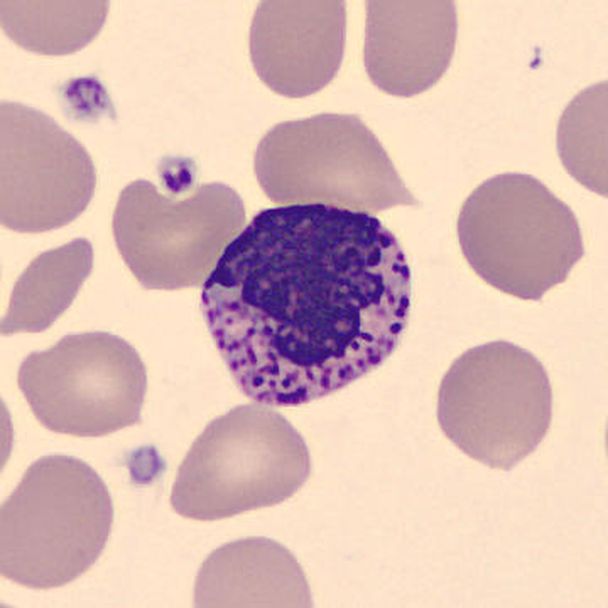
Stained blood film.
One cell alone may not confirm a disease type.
This is a basophil.